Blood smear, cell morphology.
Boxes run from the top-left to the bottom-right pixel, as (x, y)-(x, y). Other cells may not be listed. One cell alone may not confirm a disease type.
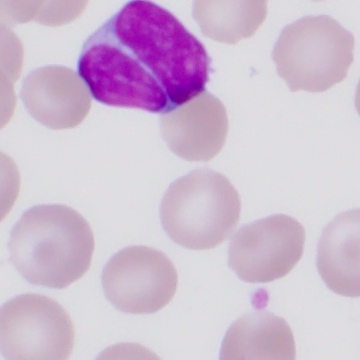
Follicular lymphoma cell: (75, 0)-(212, 116)